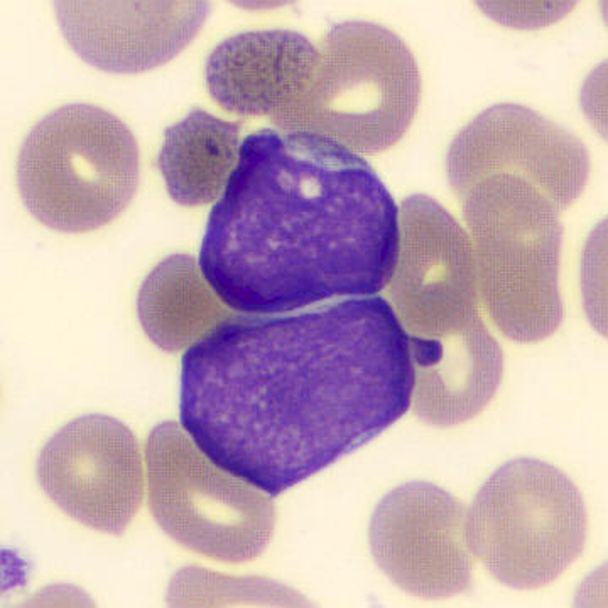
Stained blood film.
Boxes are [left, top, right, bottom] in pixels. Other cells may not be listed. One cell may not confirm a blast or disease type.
Undifferentiated blast: [174, 293, 417, 497]
Undifferentiated blast: [198, 126, 400, 317]